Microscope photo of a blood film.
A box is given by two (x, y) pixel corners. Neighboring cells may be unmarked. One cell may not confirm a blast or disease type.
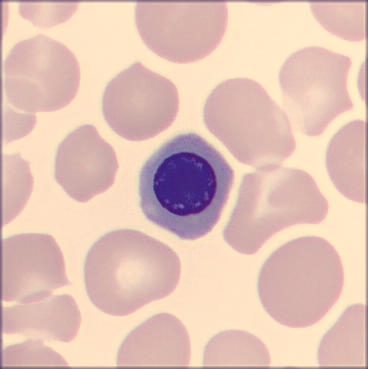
Erythroblast: (136, 132)-(233, 239)